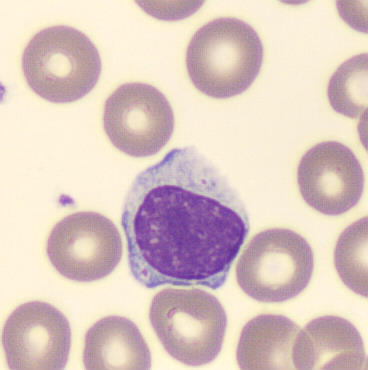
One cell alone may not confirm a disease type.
Peripheral blood smear.
Classified as a large granular lymphocyte.